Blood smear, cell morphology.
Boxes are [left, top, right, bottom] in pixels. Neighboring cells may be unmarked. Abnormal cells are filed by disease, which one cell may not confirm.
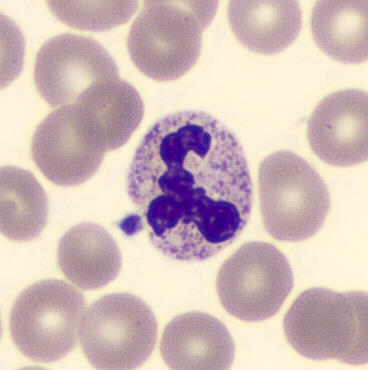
Neutrophil: [126, 106, 256, 263]